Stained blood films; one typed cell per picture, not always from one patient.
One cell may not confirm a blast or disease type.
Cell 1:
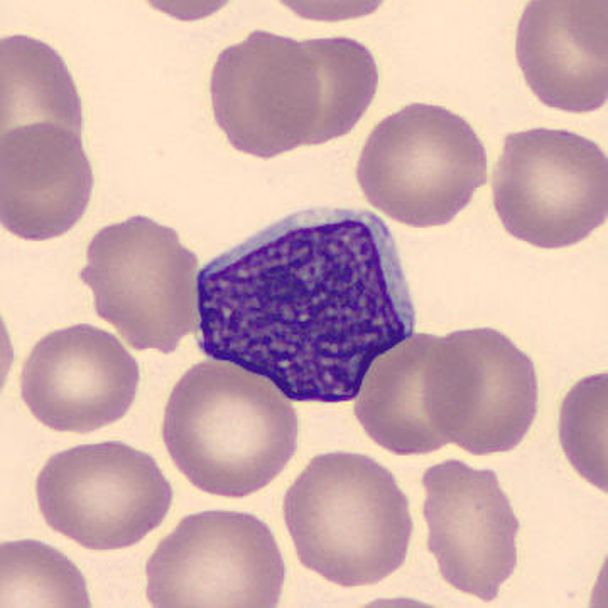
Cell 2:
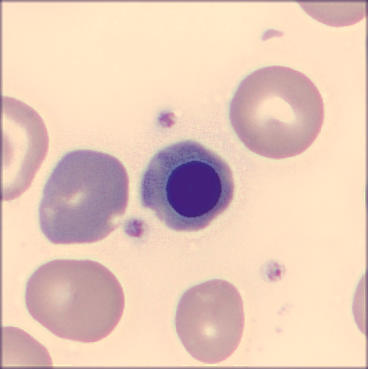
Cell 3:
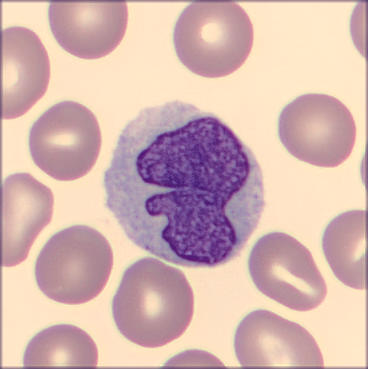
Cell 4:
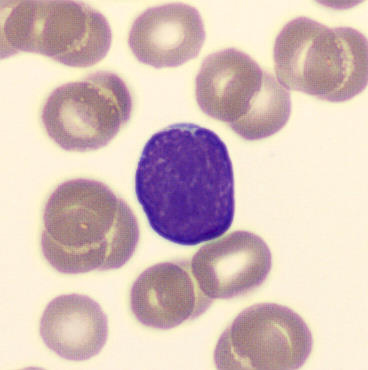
Cell 1: undifferentiated blast
Cell 2: erythroblast
Cell 3: monocyte
Cell 4: mantle cell lymphoma cell